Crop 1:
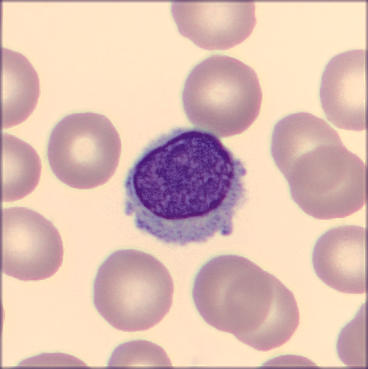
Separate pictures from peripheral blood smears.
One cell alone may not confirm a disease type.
Lymphocyte.
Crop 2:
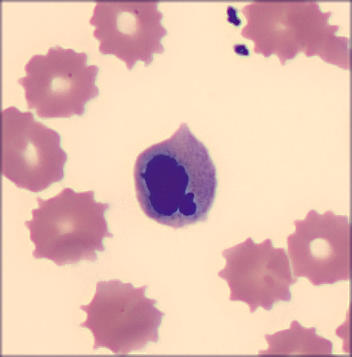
Erythroblast.
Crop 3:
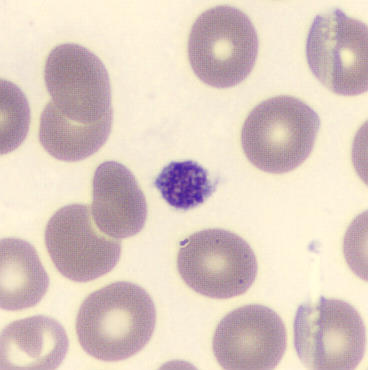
Giant platelet.
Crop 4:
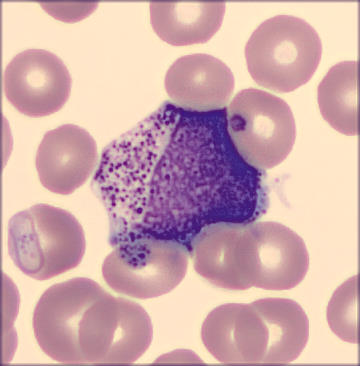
Myelocyte.